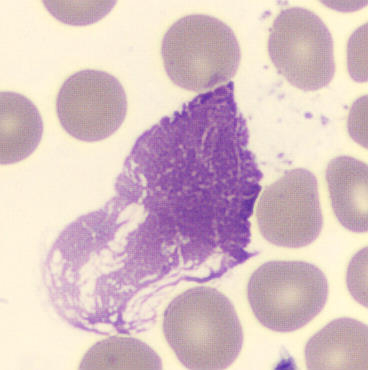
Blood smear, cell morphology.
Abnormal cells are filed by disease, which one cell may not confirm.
The cell is a lysed cell.